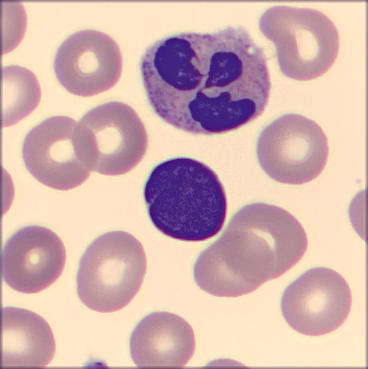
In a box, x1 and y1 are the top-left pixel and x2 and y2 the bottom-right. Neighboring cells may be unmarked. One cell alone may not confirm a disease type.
Stained blood film.
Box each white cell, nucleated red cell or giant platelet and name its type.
Neutrophil: x1=132 y1=19 x2=270 y2=128
Follicular lymphoma cell: x1=140 y1=154 x2=227 y2=242